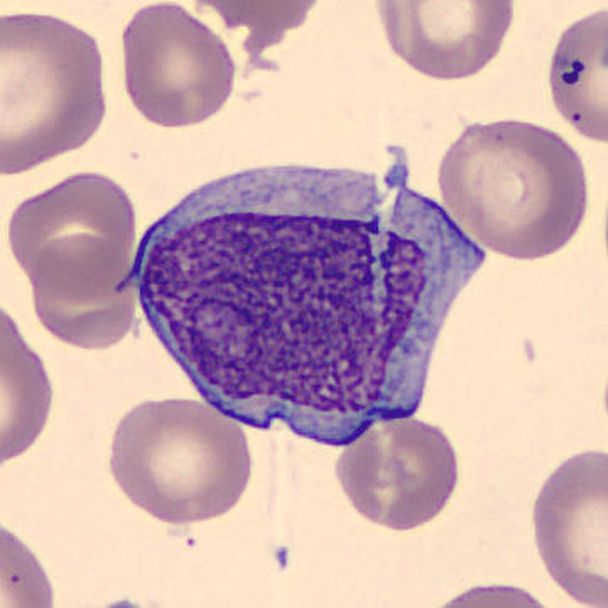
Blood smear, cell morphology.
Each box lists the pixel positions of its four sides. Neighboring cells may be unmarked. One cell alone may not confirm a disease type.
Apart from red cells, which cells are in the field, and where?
Myeloblast: left=135, top=159, right=482, bottom=445